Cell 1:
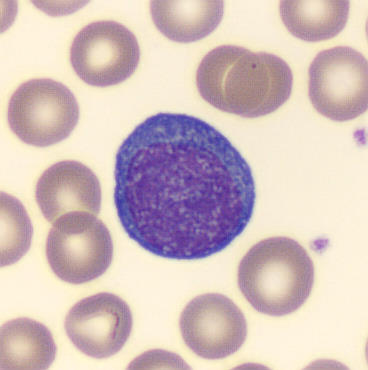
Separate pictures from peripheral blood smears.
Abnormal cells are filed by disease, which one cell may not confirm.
Hyperbasophilic/activated lymphocyte.
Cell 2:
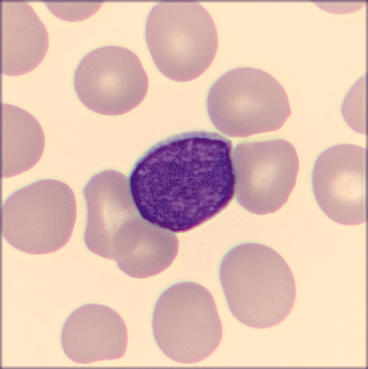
Chronic lymphocytic leukemia cell.